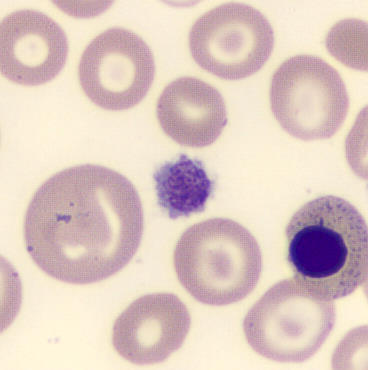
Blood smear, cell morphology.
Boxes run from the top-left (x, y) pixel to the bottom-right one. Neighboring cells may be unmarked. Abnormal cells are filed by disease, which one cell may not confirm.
Giant platelet: (134, 125) to (218, 232)